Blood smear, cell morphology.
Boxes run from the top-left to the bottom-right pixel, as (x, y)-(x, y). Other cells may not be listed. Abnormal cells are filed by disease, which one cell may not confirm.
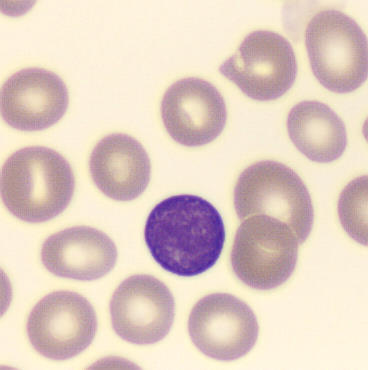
Follicular lymphoma cell: (141, 190)-(228, 277)